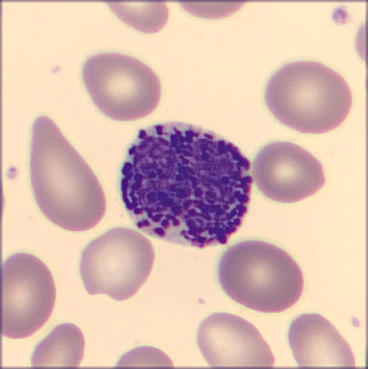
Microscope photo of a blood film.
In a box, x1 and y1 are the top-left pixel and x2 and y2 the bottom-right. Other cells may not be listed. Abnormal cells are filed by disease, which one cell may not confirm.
x1=117 y1=118 x2=254 y2=249: basophil